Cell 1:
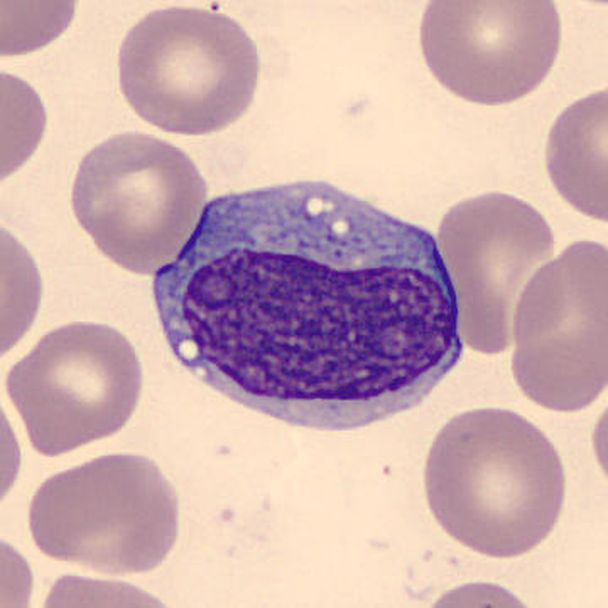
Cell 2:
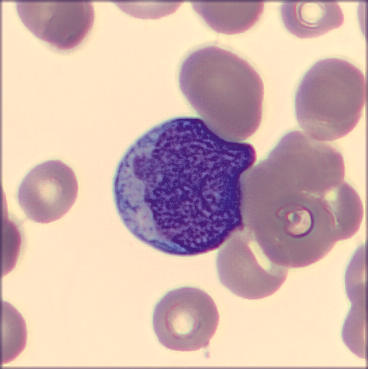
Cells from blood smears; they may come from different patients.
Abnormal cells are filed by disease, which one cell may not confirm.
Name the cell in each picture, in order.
Cell 1: marginal zone lymphoma cell
Cell 2: myeloblast